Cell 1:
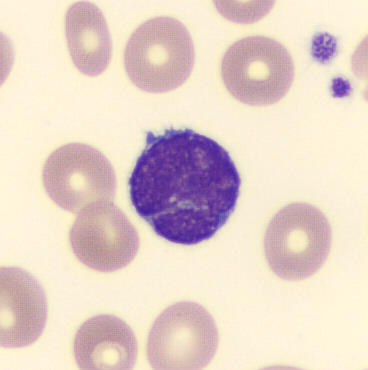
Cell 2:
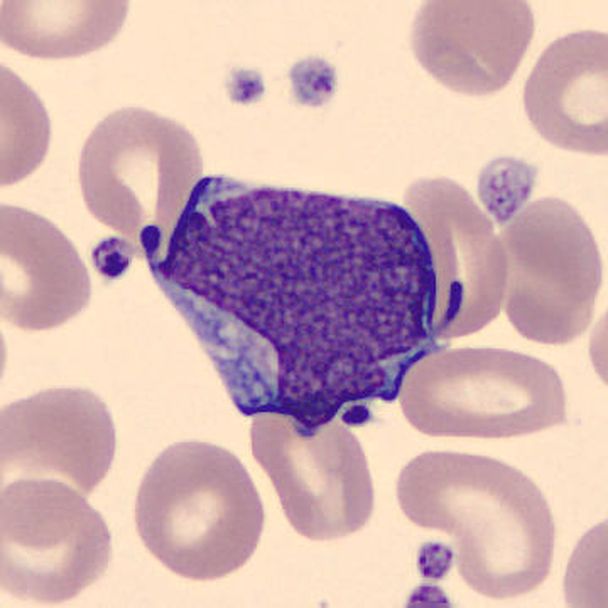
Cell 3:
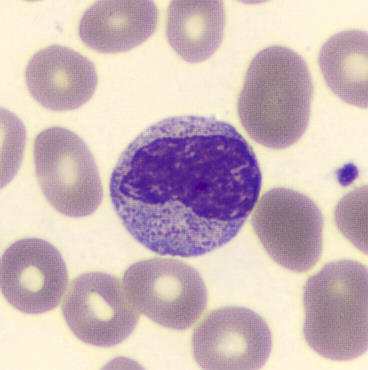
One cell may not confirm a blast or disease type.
Cells from blood smears; they may come from different patients.
Cell 1: mantle cell lymphoma cell
Cell 2: myeloblast
Cell 3: metamyelocyte